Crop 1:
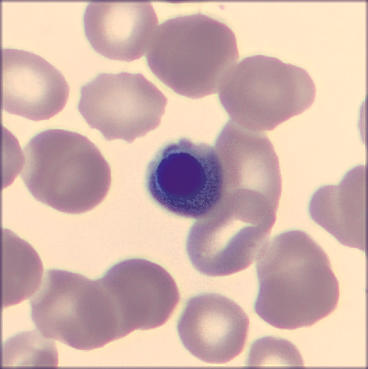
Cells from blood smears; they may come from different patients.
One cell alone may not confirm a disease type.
Erythroblast.
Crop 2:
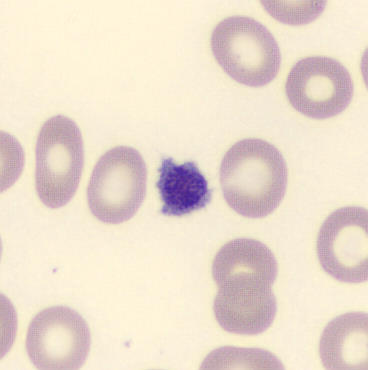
Giant platelet.
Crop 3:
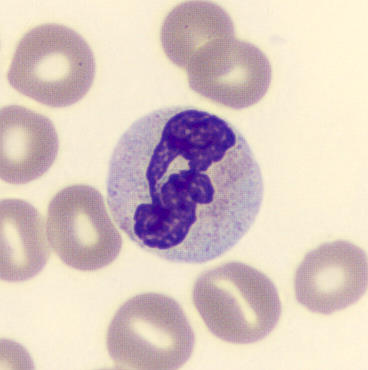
Neutrophil.
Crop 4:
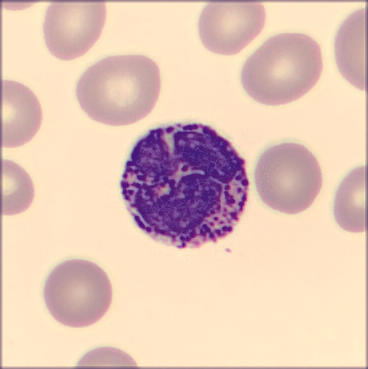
Basophil.
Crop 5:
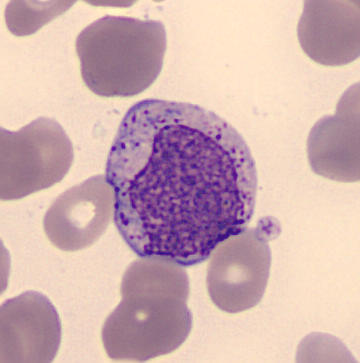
Myelocyte.
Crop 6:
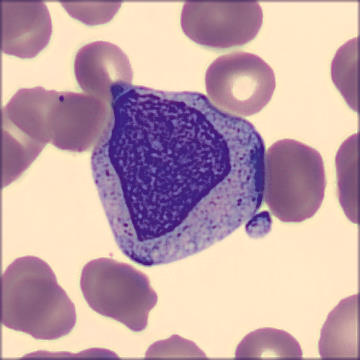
Acute promyelocytic leukemia (AML-M3) cell.